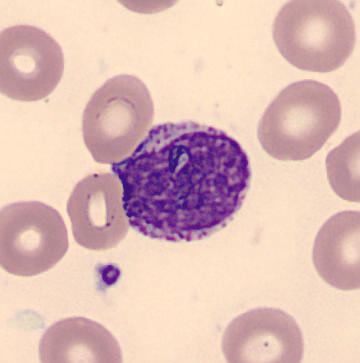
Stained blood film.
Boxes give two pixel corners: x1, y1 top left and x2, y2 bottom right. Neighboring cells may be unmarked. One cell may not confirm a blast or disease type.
Myelocyte: x1=113 y1=117 x2=253 y2=245